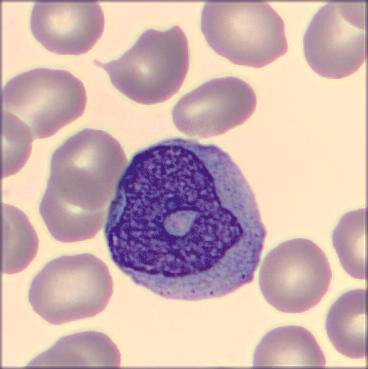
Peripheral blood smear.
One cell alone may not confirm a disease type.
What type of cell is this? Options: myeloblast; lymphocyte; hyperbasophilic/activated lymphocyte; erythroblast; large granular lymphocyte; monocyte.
Monocyte.